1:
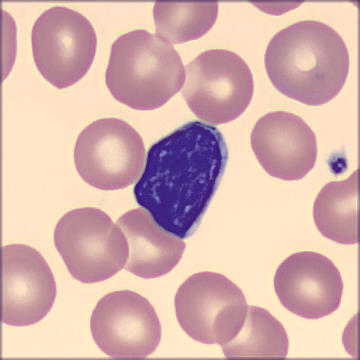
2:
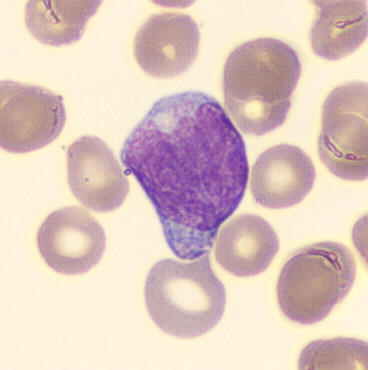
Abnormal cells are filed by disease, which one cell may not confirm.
Stained blood films; one typed cell per picture, not always from one patient.
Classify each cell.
1: chronic lymphocytic leukemia cell
2: acute promyelocytic leukemia (AML-M3) cell